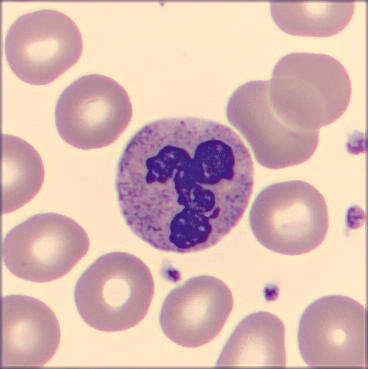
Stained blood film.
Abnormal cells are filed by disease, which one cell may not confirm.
Classified as a neutrophil.